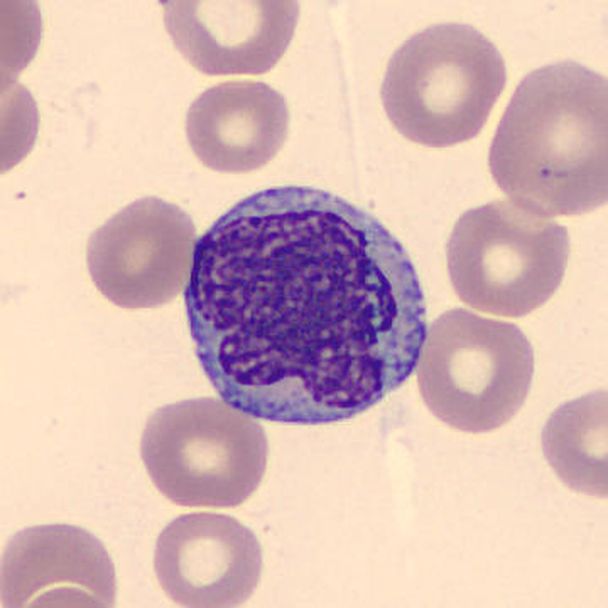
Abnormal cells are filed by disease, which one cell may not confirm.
Peripheral blood smear.
Cell type: monoblast.